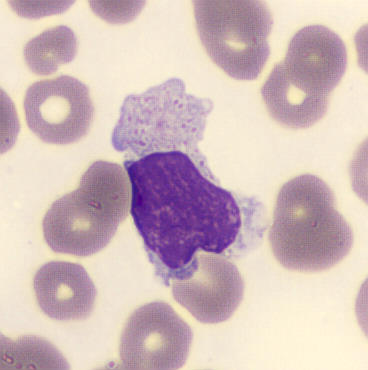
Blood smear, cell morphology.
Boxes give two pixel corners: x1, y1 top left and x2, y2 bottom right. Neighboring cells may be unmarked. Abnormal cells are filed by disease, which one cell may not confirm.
Large granular lymphocyte: x1=110 y1=75 x2=262 y2=289